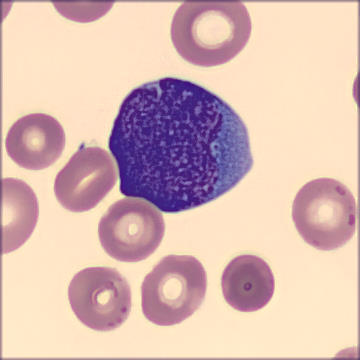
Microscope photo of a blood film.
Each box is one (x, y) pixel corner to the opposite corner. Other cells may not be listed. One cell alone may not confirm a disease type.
Lymphoblast: (106, 76) to (254, 216)